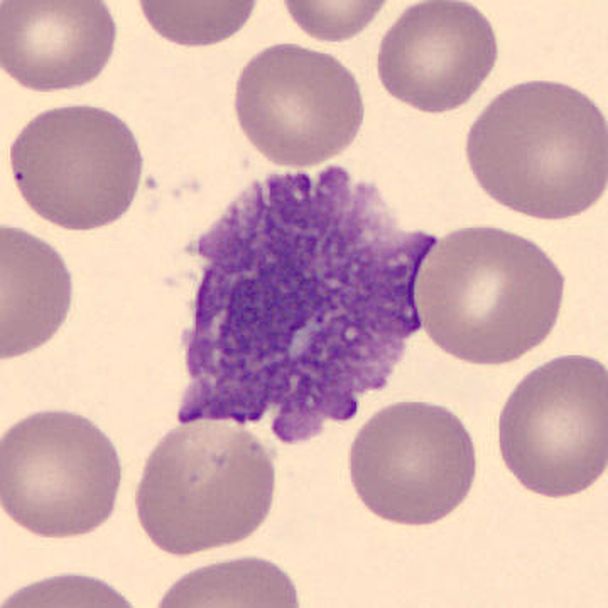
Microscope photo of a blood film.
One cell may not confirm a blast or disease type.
The cell is a lysed cell.